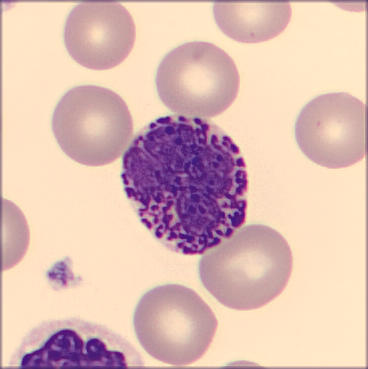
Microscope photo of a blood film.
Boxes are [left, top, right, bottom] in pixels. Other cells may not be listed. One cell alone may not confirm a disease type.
Basophil: [119, 113, 250, 257]